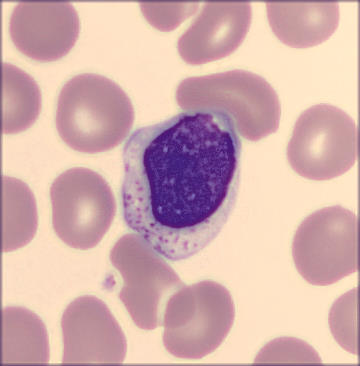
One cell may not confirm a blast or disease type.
Blood smear, cell morphology.
Large granular lymphocyte.